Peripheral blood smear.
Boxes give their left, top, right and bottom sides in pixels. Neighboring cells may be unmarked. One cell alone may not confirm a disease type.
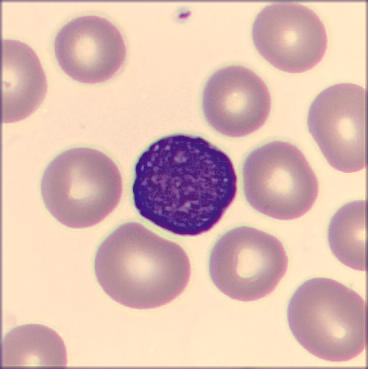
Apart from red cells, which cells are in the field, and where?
Lymphoblast: left=130, top=131, right=238, bottom=237